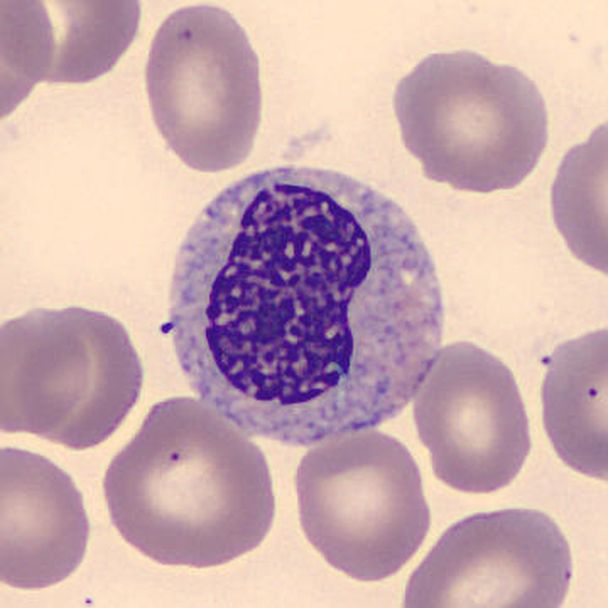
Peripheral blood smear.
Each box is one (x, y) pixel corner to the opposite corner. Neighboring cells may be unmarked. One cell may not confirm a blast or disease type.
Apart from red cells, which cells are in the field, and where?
Myelocyte: (163, 164) to (447, 449)